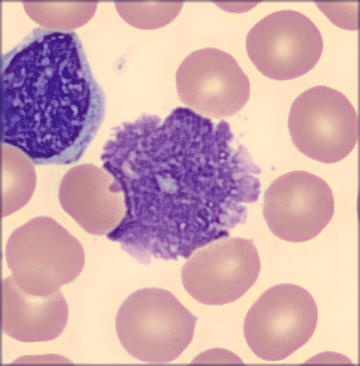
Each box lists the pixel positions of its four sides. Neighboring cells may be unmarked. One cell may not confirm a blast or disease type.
Peripheral blood smear.
left=99, top=106, right=258, bottom=263: lysed cell